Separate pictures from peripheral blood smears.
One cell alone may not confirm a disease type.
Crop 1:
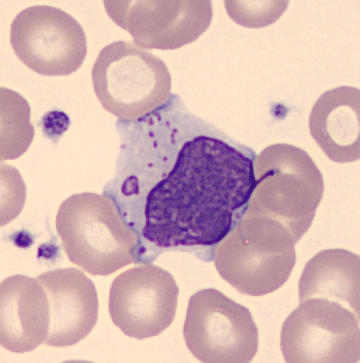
Large granular lymphocyte.
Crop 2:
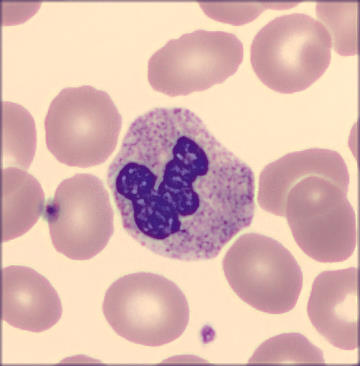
Neutrophil.
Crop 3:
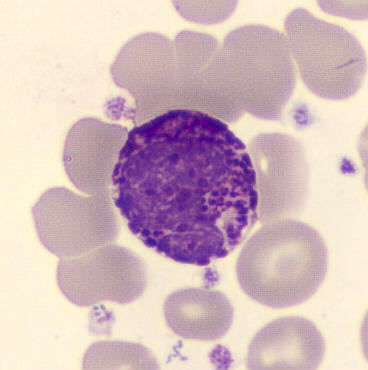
Basophil.
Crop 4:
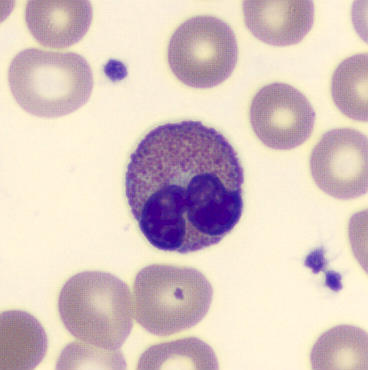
Eosinophil.
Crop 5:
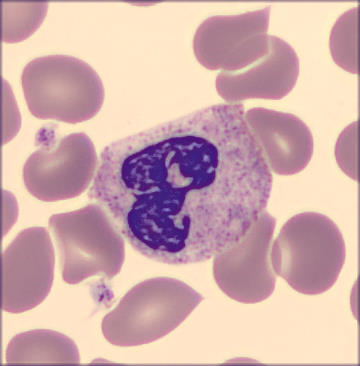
Neutrophil.
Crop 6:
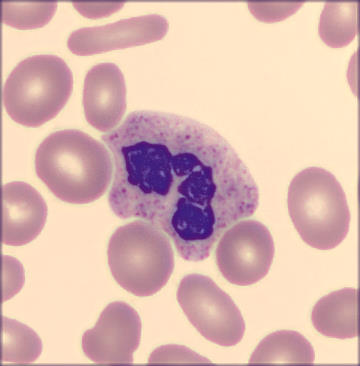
Neutrophil.
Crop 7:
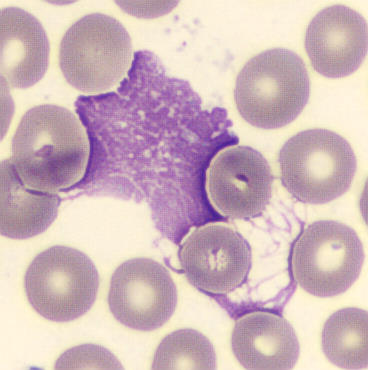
Lysed cell.
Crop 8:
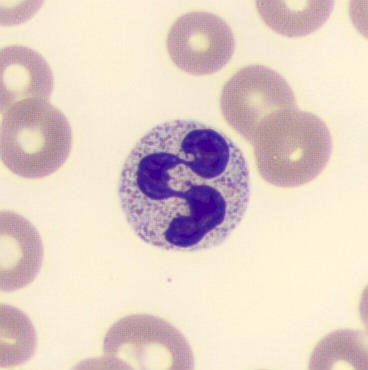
Neutrophil.